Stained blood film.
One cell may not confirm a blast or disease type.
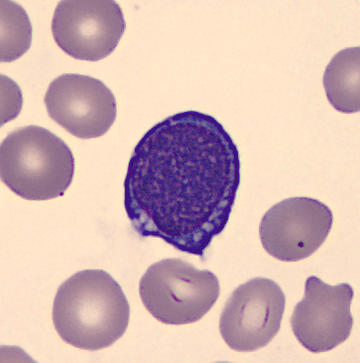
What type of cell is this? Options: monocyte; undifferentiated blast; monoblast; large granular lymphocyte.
Undifferentiated blast.